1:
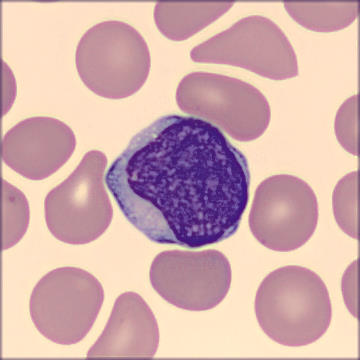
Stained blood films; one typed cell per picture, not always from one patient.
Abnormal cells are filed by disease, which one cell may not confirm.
Chronic lymphocytic leukemia cell.
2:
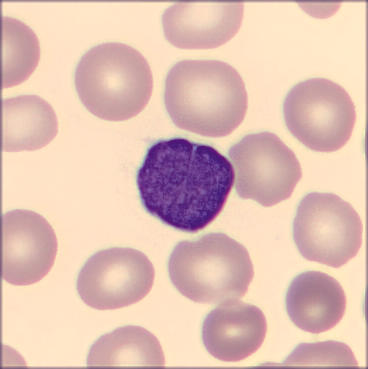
Follicular lymphoma cell.